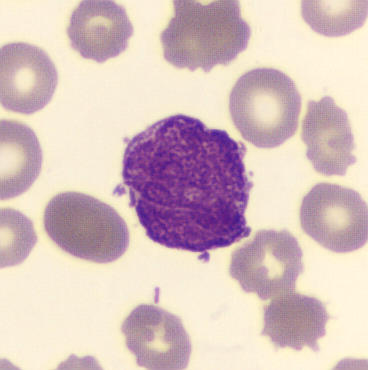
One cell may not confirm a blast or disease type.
Stained blood film.
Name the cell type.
This is an acute promyelocytic leukemia (AML-M3) cell.